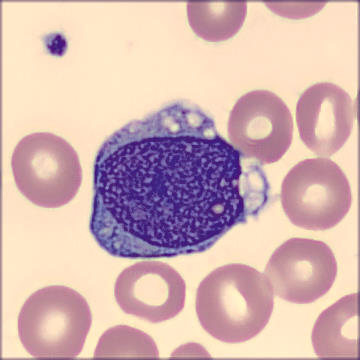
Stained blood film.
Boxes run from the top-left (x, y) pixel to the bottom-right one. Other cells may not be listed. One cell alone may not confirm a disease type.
Myeloblast: (88, 98) to (258, 261)